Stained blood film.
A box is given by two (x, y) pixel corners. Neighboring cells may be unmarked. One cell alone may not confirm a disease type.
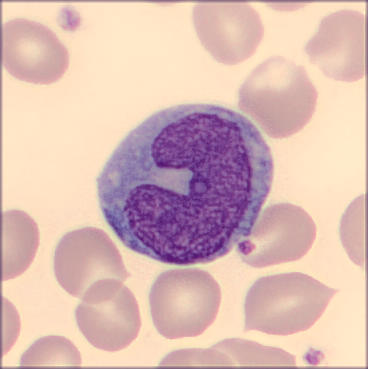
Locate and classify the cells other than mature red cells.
Monocyte: (95, 99)-(274, 266)